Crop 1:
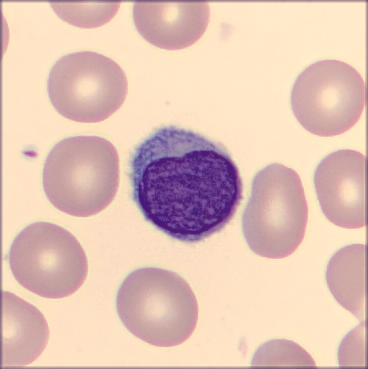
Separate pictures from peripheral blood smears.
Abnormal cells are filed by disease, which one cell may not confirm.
Lymphocyte.
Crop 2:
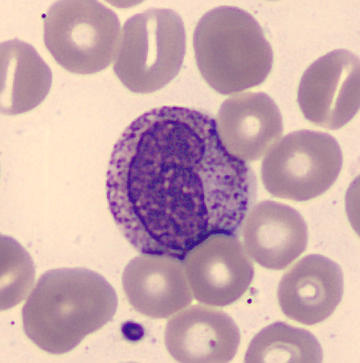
Metamyelocyte.
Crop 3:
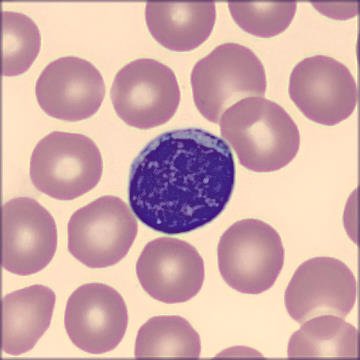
Chronic lymphocytic leukemia cell.
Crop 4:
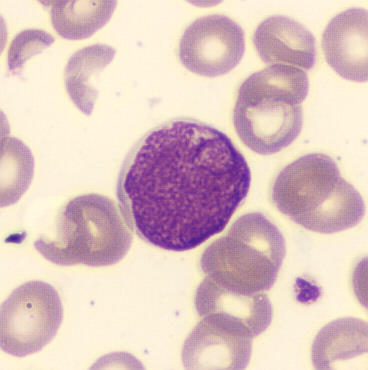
Lymphoblast.